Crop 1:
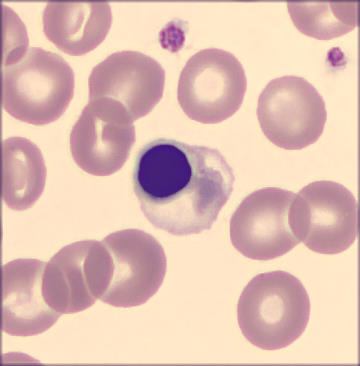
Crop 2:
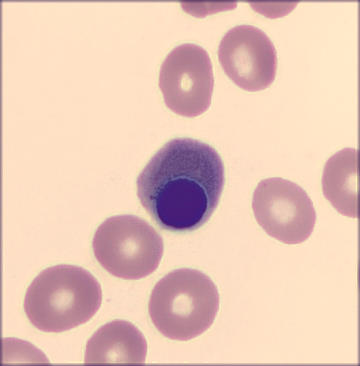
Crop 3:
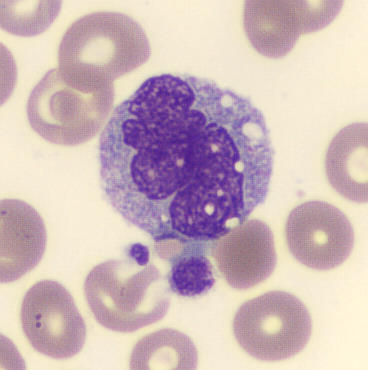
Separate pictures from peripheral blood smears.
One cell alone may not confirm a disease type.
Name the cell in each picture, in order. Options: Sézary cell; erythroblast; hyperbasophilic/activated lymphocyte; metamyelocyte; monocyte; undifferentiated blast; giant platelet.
Crop 1: erythroblast
Crop 2: erythroblast
Crop 3: monocyte